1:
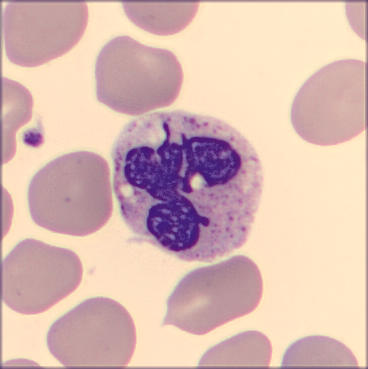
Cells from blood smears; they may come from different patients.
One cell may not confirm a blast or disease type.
Neutrophil.
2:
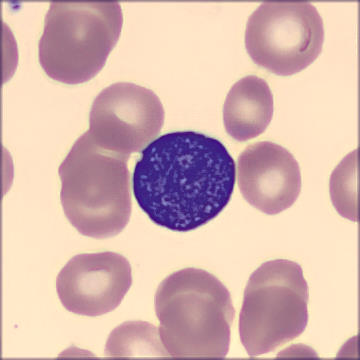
Undifferentiated blast.
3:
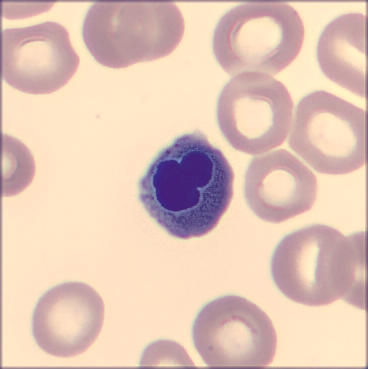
Erythroblast.